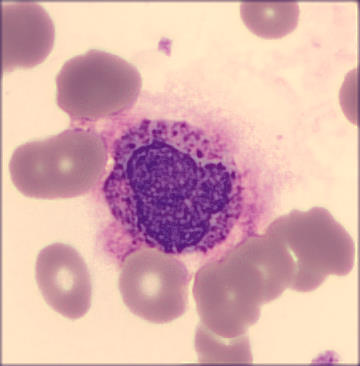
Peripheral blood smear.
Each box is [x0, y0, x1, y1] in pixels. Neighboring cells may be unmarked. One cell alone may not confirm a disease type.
Basophil: [88, 82, 270, 264]